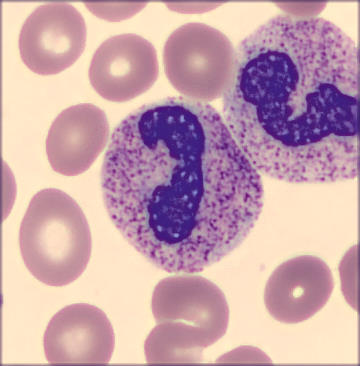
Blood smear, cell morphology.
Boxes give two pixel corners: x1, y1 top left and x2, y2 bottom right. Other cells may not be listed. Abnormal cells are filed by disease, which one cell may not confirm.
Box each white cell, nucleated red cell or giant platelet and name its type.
Neutrophil: x1=96 y1=96 x2=265 y2=275
Neutrophil: x1=218 y1=13 x2=358 y2=184